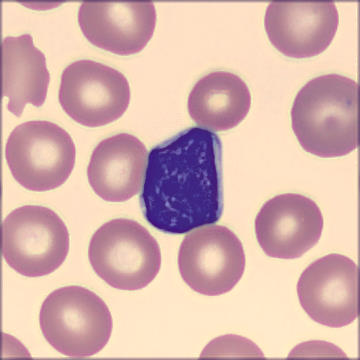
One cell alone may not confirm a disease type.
Stained blood film.
Chronic lymphocytic leukemia cell.